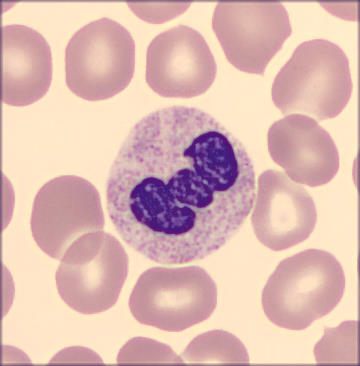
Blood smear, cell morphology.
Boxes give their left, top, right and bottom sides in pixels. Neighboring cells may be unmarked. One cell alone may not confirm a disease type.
left=104, top=105, right=255, bottom=266: neutrophil